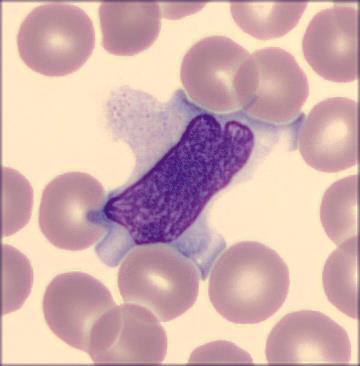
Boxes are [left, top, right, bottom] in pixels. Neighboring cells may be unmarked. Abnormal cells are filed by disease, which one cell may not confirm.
Peripheral blood smear.
Hyperbasophilic/activated lymphocyte: [94, 91, 280, 284]